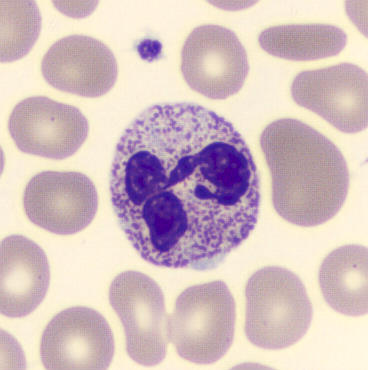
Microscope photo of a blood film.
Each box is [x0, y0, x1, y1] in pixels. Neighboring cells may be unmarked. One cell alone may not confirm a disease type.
Neutrophil: [105, 100, 264, 274]